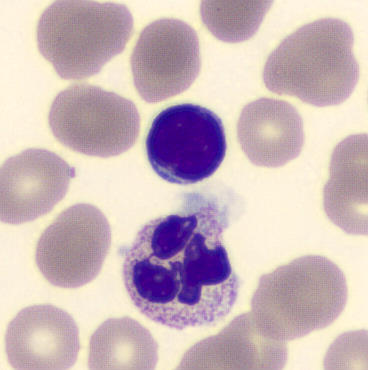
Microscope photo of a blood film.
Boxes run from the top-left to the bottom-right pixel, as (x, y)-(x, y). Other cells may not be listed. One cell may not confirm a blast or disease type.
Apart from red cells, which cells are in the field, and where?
Neutrophil: (108, 193)-(258, 328)
Chronic lymphocytic leukemia cell: (142, 100)-(229, 185)